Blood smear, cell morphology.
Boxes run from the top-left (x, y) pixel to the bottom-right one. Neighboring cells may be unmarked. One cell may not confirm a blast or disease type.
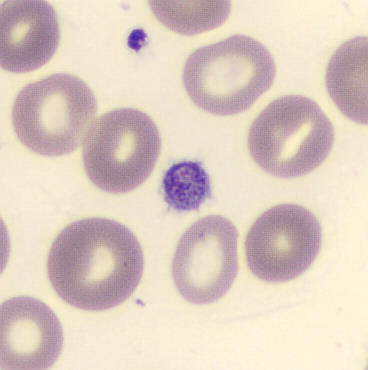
Giant platelet: (158, 152) to (214, 215)